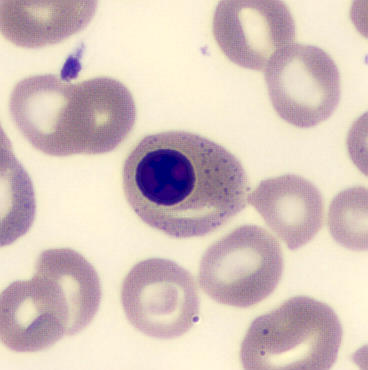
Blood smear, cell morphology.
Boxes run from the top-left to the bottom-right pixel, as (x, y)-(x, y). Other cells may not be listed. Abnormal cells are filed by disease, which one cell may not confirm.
(122, 127)-(247, 239): erythroblast